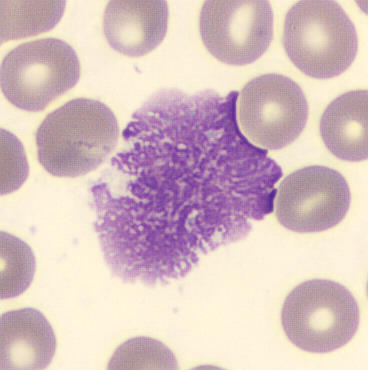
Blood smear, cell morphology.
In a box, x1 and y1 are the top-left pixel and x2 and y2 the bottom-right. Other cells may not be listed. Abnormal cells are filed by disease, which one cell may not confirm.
Lysed cell: x1=87 y1=86 x2=283 y2=289